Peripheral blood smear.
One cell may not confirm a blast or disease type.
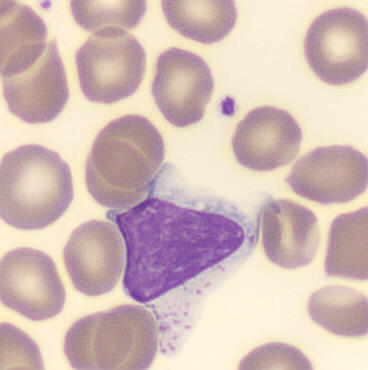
Large granular lymphocyte.